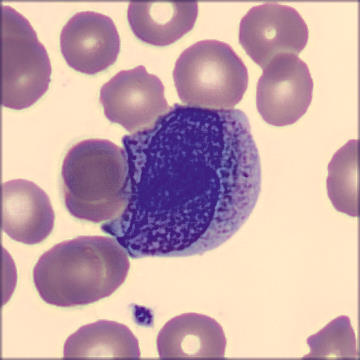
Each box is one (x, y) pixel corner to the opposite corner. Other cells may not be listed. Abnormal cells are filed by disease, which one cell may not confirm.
Peripheral blood smear.
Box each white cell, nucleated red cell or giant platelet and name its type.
Acute promyelocytic leukemia (AML-M3) cell: (99, 104) to (265, 259)